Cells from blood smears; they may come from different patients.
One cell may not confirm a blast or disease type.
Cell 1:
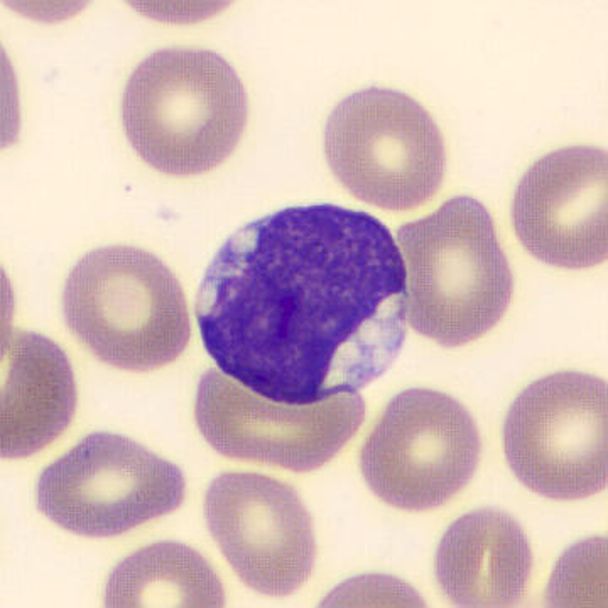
Undifferentiated blast.
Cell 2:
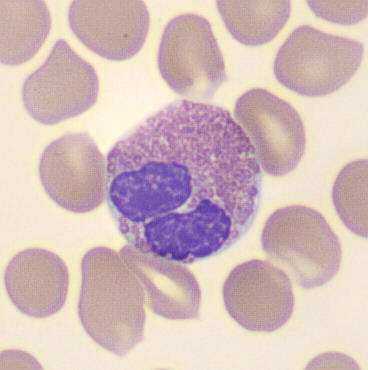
Eosinophil.
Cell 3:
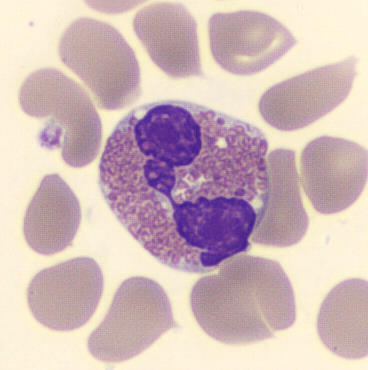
Eosinophil.
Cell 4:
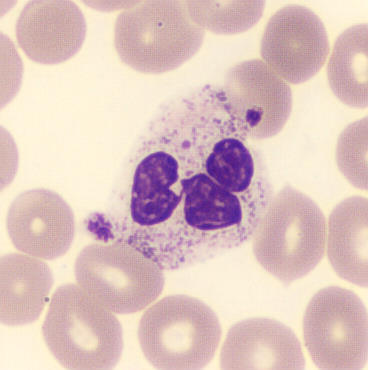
Neutrophil.
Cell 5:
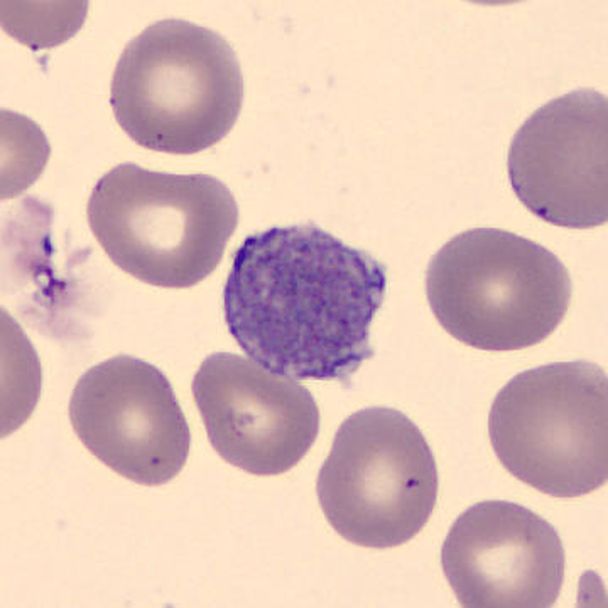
Giant platelet.
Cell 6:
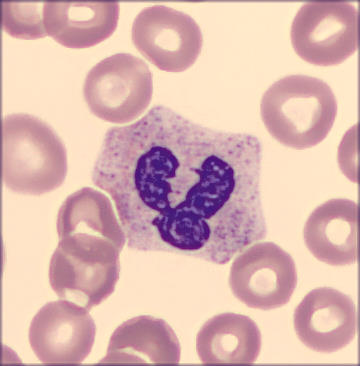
Neutrophil.